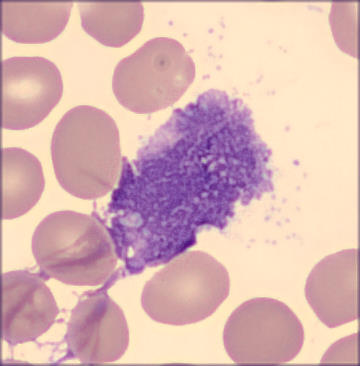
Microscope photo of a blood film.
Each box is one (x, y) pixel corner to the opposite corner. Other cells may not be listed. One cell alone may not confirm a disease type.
Lysed cell: (105, 89) to (270, 275)